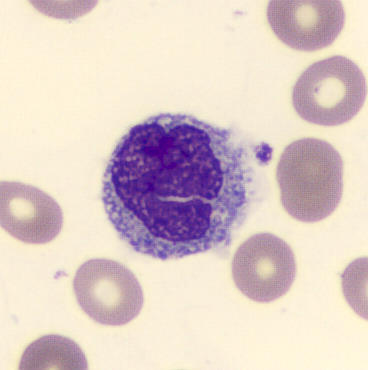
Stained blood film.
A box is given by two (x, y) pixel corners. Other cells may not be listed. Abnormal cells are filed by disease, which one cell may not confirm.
Monocyte: (96, 108)-(256, 263)